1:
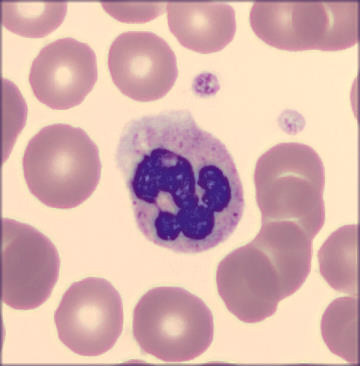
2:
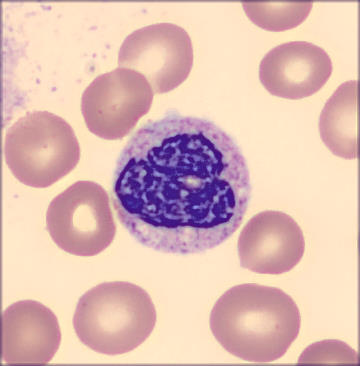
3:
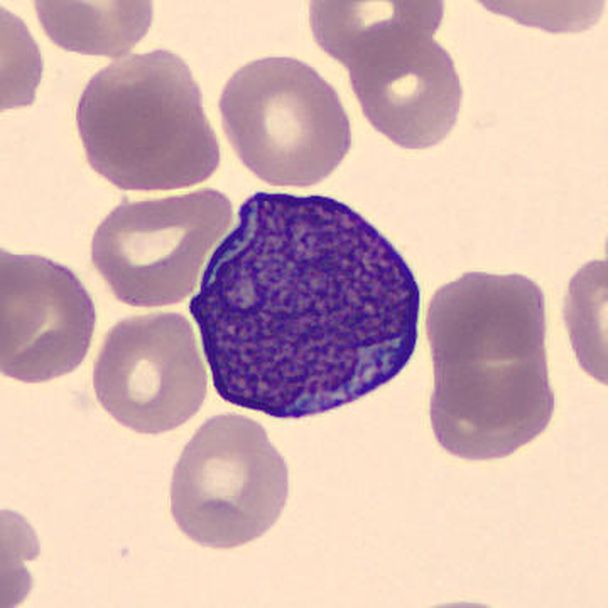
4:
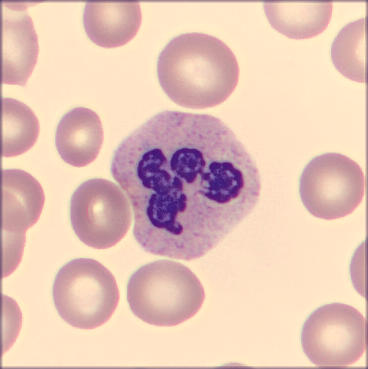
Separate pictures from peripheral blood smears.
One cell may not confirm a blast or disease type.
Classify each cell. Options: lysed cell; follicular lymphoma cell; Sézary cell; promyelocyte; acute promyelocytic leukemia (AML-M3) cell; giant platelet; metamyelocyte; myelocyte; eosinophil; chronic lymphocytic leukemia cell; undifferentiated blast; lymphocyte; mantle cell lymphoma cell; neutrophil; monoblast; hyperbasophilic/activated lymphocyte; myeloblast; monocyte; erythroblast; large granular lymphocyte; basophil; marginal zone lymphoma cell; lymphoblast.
1: neutrophil
2: neutrophil
3: myeloblast
4: neutrophil